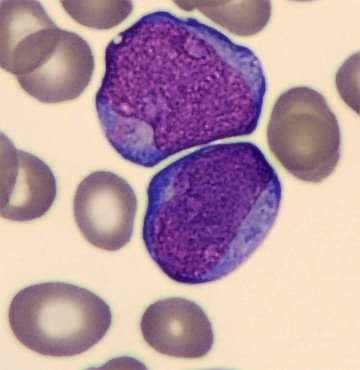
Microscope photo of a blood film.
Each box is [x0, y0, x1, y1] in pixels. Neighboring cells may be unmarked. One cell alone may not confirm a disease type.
Myeloblast: [92, 8, 267, 167]
Myeloblast: [138, 139, 283, 286]